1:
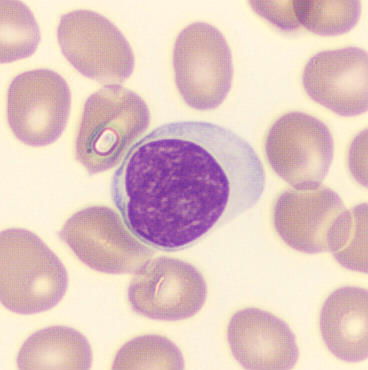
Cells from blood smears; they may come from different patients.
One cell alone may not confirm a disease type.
Sézary cell.
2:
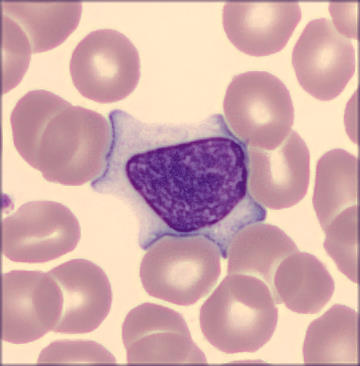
Hyperbasophilic/activated lymphocyte.